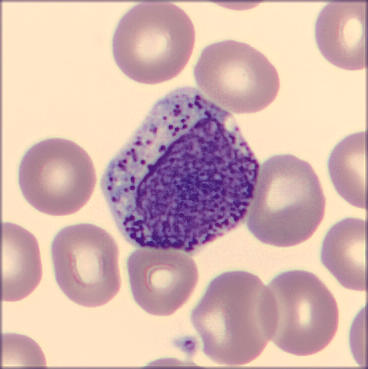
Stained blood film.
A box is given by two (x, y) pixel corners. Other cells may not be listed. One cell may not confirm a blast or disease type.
(98, 88)-(260, 253): myelocyte